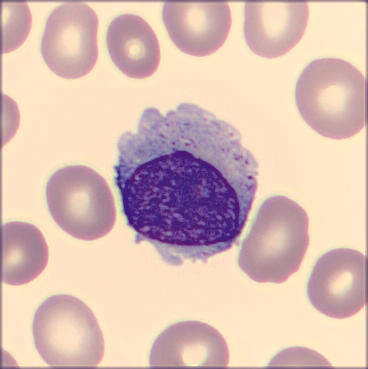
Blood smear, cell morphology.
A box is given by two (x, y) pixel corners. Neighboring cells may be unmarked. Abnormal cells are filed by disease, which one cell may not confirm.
Large granular lymphocyte: (112, 103)-(259, 266)